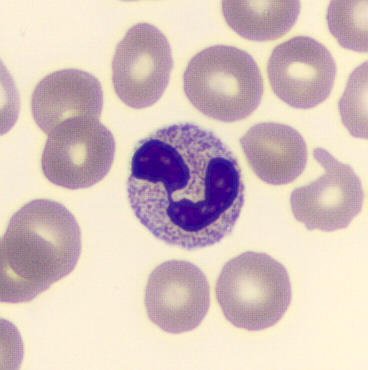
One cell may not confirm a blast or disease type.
Blood smear, cell morphology.
Neutrophil.